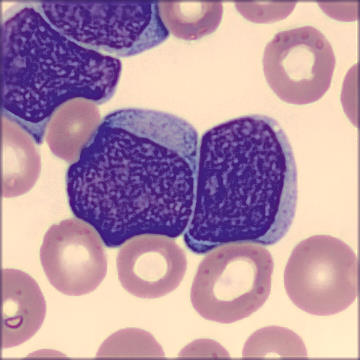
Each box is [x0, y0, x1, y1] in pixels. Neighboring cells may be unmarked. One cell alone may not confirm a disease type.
Blood smear, cell morphology.
Undifferentiated blast: [6, 17, 98, 126]
Undifferentiated blast: [66, 105, 198, 248]
Undifferentiated blast: [188, 113, 299, 255]
3 cells are marked: undifferentiated blast (3).